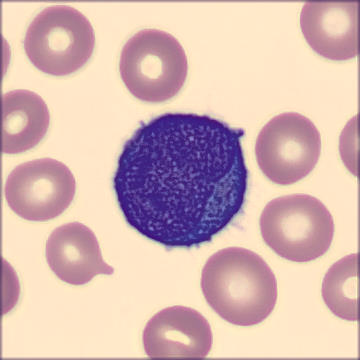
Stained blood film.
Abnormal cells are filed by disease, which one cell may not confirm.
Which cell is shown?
Acute promyelocytic leukemia (AML-M3) cell.